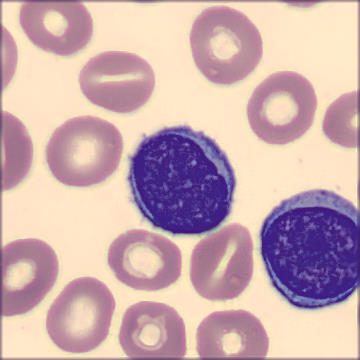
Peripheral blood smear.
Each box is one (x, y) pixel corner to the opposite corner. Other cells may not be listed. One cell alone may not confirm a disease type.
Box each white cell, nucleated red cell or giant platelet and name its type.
Lymphocyte: (125, 122) to (238, 235)
Lymphocyte: (258, 187) to (358, 311)